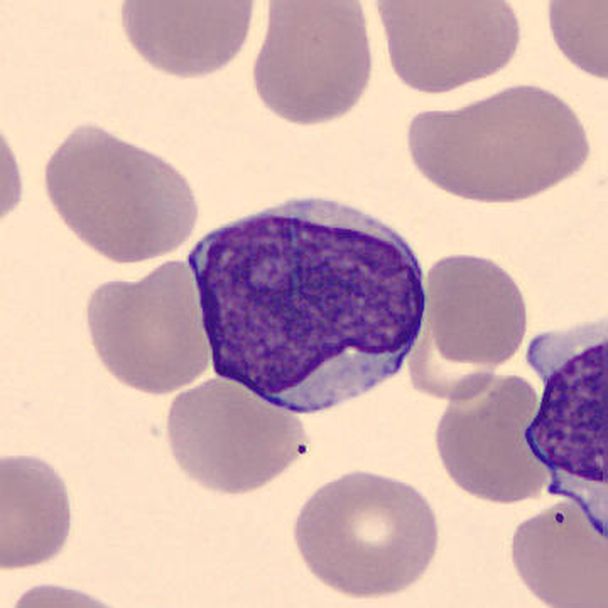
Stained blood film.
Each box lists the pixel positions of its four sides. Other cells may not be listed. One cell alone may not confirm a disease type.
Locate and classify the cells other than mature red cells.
Marginal zone lymphoma cell: left=188, top=192, right=429, bottom=416
Marginal zone lymphoma cell: left=524, top=310, right=606, bottom=551